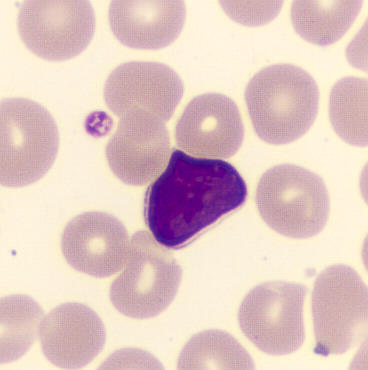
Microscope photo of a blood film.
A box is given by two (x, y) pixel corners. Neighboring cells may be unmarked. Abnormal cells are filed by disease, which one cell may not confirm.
Follicular lymphoma cell: (143, 147)-(246, 249)